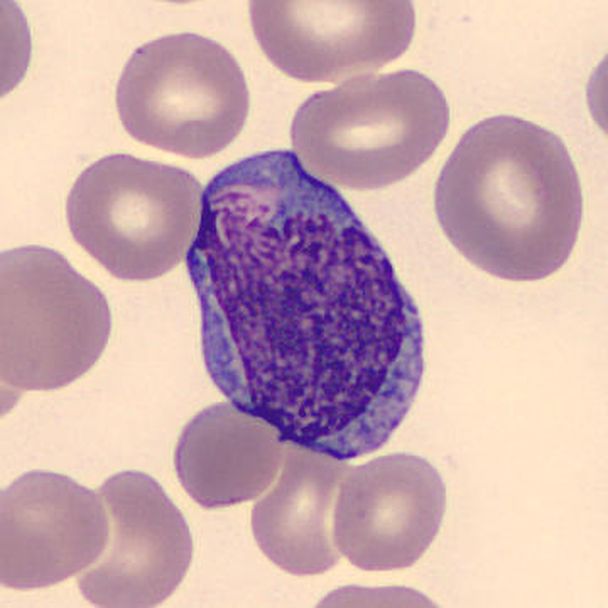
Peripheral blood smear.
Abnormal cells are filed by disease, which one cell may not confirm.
Monoblast.